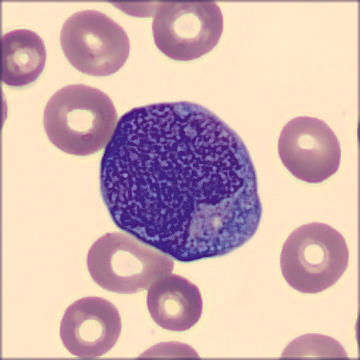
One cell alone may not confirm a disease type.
Microscope photo of a blood film.
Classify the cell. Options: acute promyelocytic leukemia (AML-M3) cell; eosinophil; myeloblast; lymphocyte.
Acute promyelocytic leukemia (AML-M3) cell.